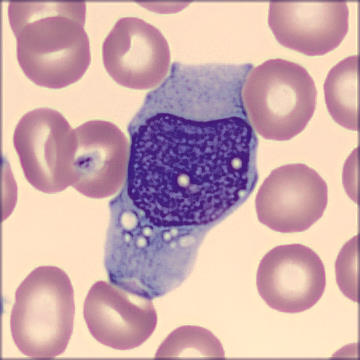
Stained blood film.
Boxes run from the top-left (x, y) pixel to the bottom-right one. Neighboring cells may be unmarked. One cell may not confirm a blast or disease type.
Monocyte: (110, 59) to (259, 301)